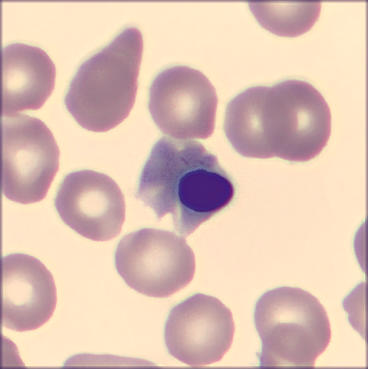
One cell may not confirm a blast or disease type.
Blood smear, cell morphology.
Erythroblast.